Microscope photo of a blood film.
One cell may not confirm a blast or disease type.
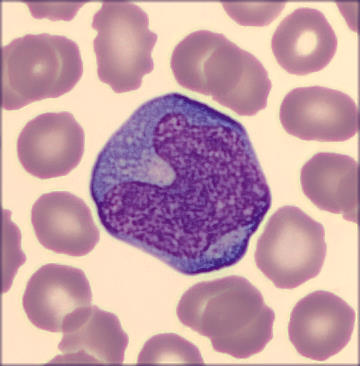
This is a hyperbasophilic/activated lymphocyte.